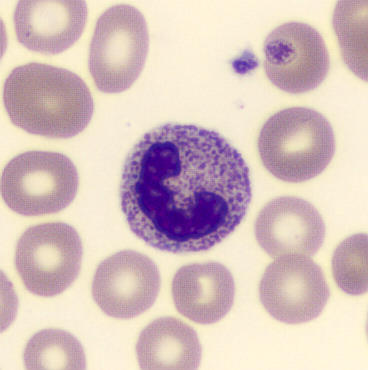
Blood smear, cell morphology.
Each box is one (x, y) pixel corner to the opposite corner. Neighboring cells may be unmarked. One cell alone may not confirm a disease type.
Neutrophil: (116, 119) to (254, 257)